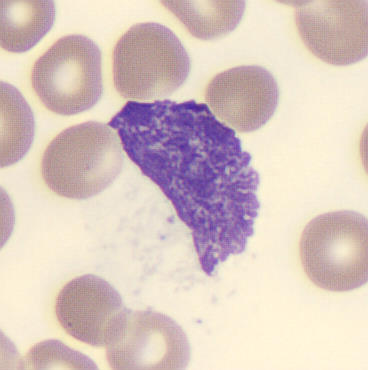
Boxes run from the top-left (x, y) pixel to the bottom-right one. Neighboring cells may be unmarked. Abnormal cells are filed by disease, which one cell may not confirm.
Peripheral blood smear.
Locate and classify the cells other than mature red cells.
Lysed cell: (110, 92) to (262, 280)